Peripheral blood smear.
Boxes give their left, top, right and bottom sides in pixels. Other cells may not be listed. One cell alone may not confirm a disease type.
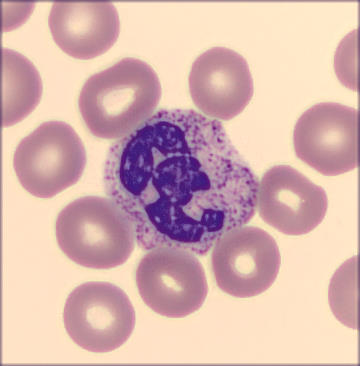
Neutrophil: left=102, top=103, right=256, bottom=257